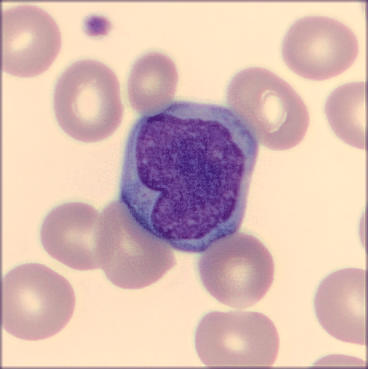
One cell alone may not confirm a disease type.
Peripheral blood smear.
Cell type: hyperbasophilic/activated lymphocyte.